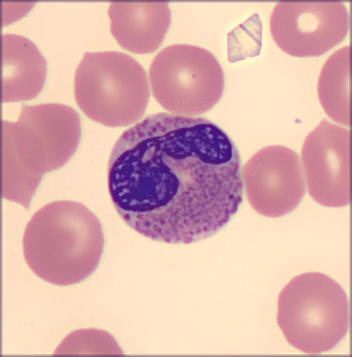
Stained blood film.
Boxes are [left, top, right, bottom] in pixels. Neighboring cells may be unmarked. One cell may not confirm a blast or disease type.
[105, 111, 244, 247]: eosinophil